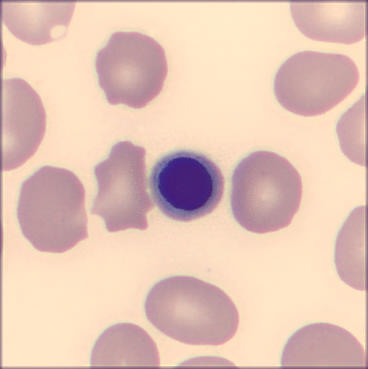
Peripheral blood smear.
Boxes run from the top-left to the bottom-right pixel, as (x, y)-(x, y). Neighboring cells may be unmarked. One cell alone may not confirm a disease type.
(149, 146)-(223, 222): erythroblast